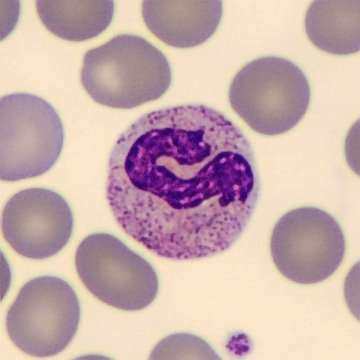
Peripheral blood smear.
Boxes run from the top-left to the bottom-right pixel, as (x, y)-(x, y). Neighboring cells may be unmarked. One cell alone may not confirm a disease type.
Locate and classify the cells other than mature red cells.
Neutrophil: (103, 102)-(262, 262)